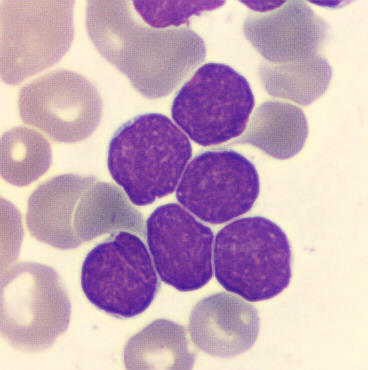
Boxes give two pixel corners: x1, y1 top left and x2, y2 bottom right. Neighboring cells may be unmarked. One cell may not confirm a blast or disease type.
Microscope photo of a blood film.
5 cells are marked: follicular lymphoma cell (5).
x1=79 y1=228 x2=158 y2=317: follicular lymphoma cell
x1=81 y1=88 x2=183 y2=199: follicular lymphoma cell
x1=170 y1=42 x2=250 y2=127: follicular lymphoma cell
x1=180 y1=117 x2=257 y2=214: follicular lymphoma cell
x1=212 y1=215 x2=296 y2=301: follicular lymphoma cell